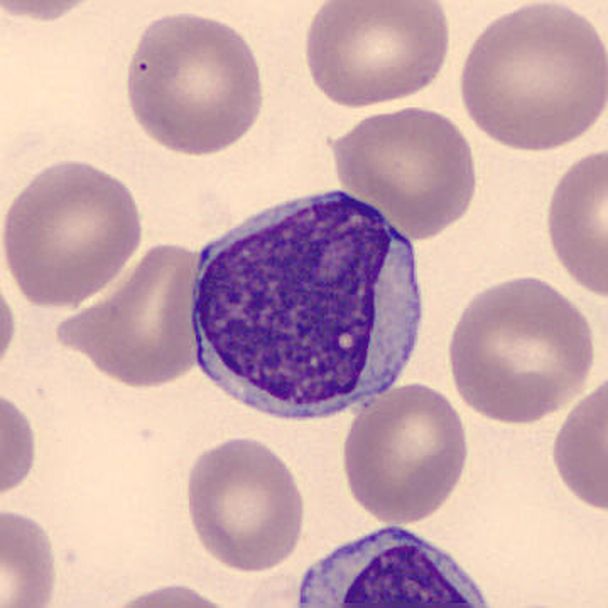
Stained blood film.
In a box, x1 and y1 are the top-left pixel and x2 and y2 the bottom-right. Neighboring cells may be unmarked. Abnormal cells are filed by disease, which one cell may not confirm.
x1=188 y1=191 x2=424 y2=423: marginal zone lymphoma cell